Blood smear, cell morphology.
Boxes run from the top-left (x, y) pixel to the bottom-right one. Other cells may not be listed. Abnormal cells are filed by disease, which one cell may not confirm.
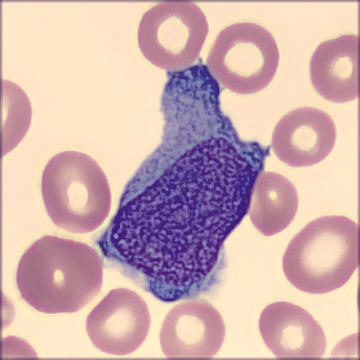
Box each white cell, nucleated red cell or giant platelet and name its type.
Myeloblast: (100, 63) to (267, 301)